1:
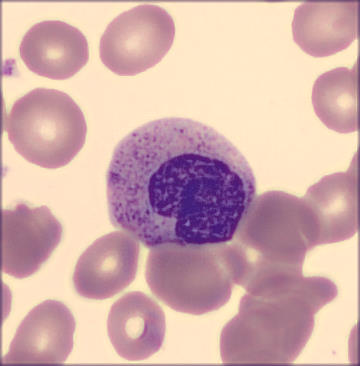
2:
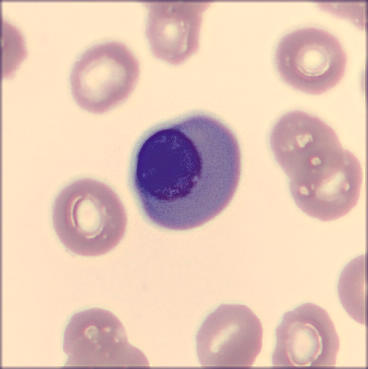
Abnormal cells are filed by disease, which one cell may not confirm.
Separate pictures from peripheral blood smears.
1: metamyelocyte
2: erythroblast